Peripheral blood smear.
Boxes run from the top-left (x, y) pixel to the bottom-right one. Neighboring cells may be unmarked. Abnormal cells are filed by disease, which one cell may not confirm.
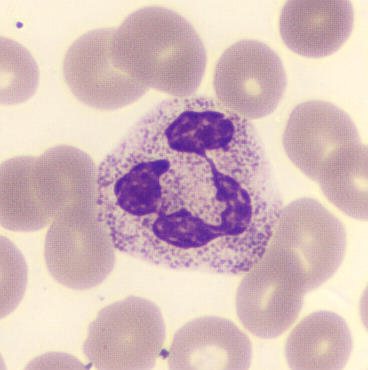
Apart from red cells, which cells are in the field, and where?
Neutrophil: (95, 93) to (282, 278)